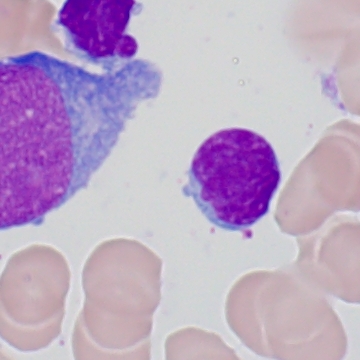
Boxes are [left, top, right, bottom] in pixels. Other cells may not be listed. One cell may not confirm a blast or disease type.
Microscope photo of a blood film.
Hyperbasophilic/activated lymphocyte: [0, 45, 115, 216]
Follicular lymphoma cell: [178, 120, 283, 231]